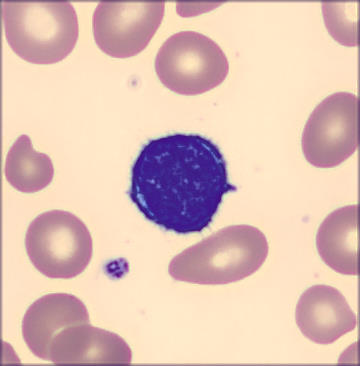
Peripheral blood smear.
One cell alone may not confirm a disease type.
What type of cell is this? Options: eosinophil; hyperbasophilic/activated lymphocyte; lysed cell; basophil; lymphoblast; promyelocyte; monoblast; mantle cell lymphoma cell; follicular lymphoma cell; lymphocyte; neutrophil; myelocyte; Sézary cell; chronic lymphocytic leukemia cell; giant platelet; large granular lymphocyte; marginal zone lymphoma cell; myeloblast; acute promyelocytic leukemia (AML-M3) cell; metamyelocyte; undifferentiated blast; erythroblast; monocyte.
This is a lymphocyte.